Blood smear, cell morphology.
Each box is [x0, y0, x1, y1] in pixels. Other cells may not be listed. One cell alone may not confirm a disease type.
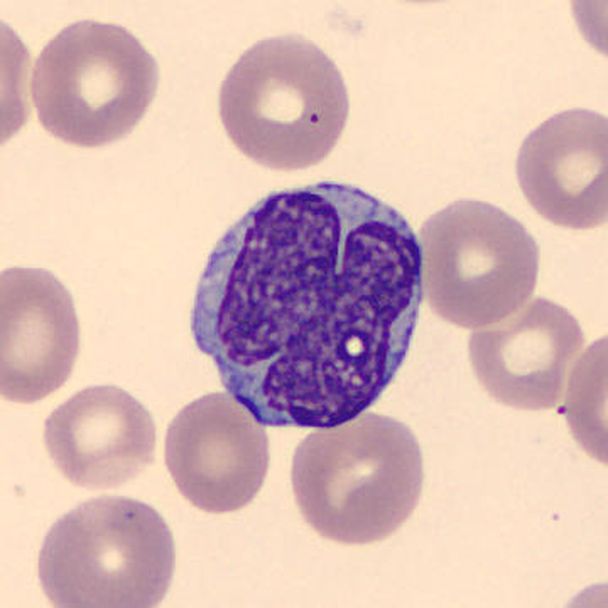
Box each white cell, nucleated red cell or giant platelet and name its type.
Monoblast: [189, 179, 427, 430]